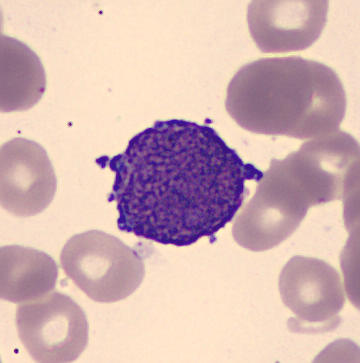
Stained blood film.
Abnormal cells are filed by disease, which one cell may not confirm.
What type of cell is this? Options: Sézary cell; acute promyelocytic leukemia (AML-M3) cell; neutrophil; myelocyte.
This is an acute promyelocytic leukemia (AML-M3) cell.